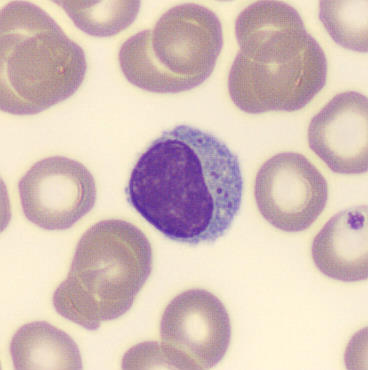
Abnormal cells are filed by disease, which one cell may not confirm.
Blood smear, cell morphology.
Large granular lymphocyte.